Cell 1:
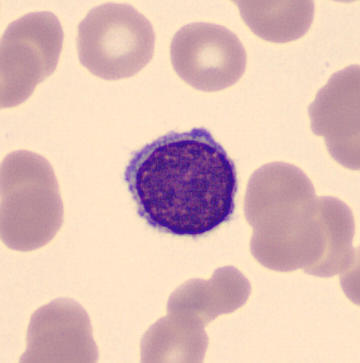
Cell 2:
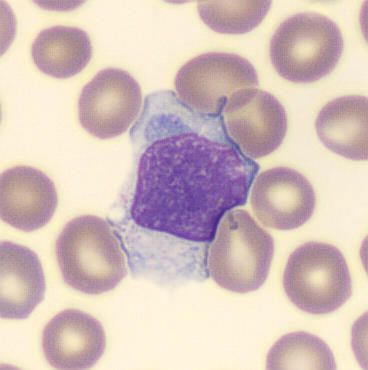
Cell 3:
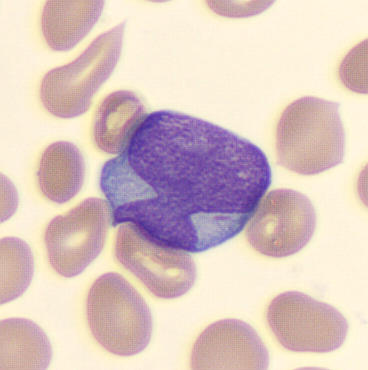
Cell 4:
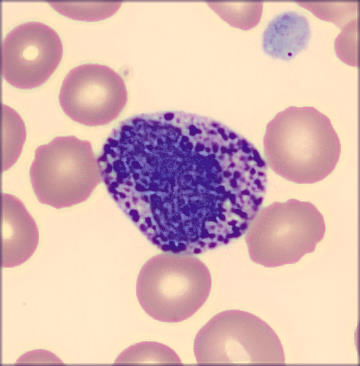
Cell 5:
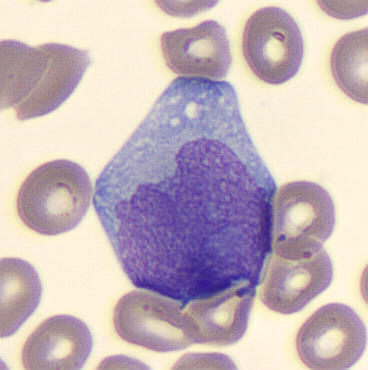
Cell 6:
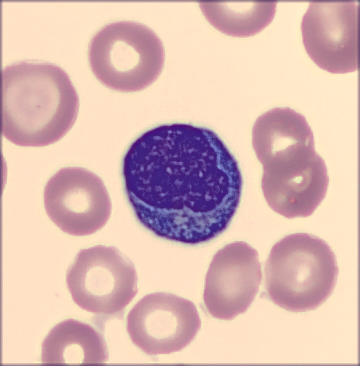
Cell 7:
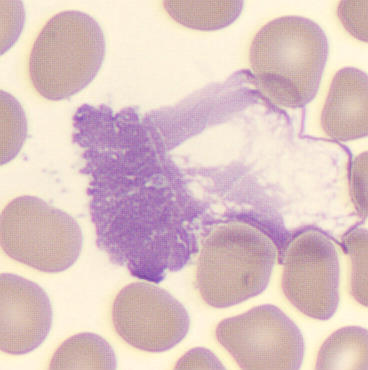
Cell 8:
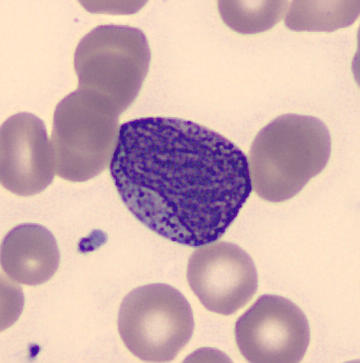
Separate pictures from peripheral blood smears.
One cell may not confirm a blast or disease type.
Cell 1: marginal zone lymphoma cell
Cell 2: hyperbasophilic/activated lymphocyte
Cell 3: myeloblast
Cell 4: basophil
Cell 5: monoblast
Cell 6: hyperbasophilic/activated lymphocyte
Cell 7: lysed cell
Cell 8: myelocyte